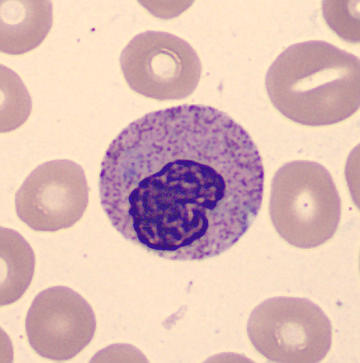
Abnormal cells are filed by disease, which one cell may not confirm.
Peripheral blood smear.
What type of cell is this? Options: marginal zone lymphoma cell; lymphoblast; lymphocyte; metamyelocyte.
Metamyelocyte.